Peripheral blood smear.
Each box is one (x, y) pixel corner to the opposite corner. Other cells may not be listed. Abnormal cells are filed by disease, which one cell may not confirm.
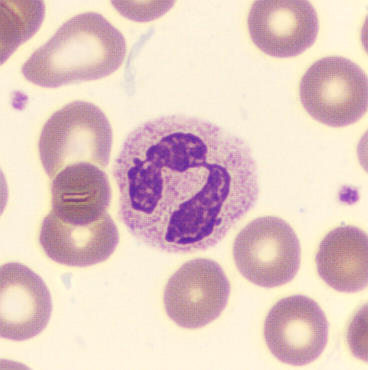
Neutrophil: (113, 109) to (258, 256)